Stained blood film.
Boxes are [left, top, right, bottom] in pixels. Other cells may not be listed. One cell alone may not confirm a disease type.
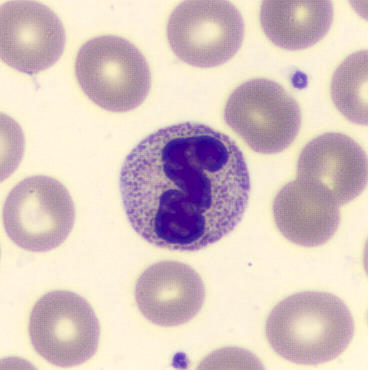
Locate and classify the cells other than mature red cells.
Neutrophil: [115, 118, 253, 254]